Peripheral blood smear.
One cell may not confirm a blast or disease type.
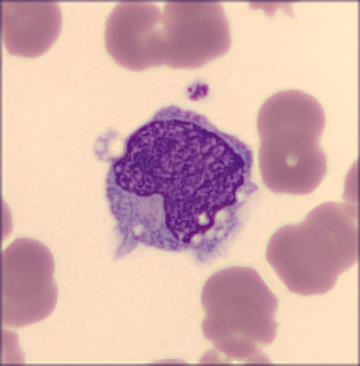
This is a monocyte.